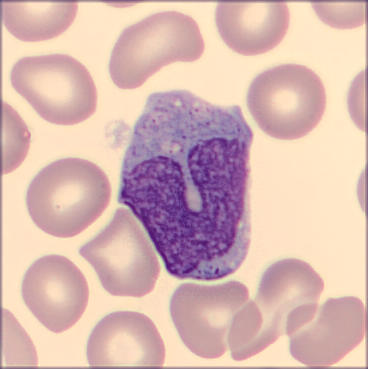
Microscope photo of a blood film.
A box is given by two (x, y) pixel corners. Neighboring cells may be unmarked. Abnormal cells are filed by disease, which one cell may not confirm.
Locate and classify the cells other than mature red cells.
Monocyte: (116, 87)-(255, 285)